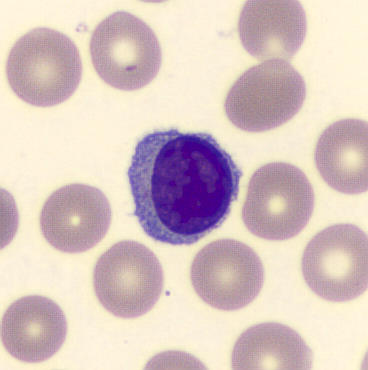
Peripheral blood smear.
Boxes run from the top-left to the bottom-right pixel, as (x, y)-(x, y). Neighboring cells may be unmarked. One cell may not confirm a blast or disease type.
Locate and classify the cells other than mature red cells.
Lymphocyte: (125, 124)-(241, 248)